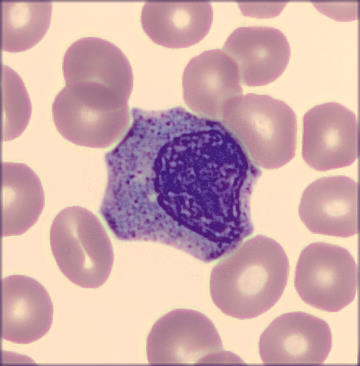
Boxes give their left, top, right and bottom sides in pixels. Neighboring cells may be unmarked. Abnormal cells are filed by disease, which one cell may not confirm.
Blood smear, cell morphology.
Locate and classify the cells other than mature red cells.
Myelocyte: left=98, top=105, right=257, bottom=264